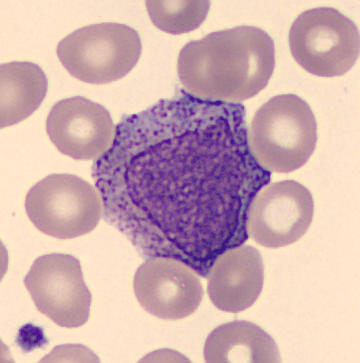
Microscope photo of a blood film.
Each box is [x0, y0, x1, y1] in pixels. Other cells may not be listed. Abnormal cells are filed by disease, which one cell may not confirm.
[90, 87, 263, 282]: promyelocyte